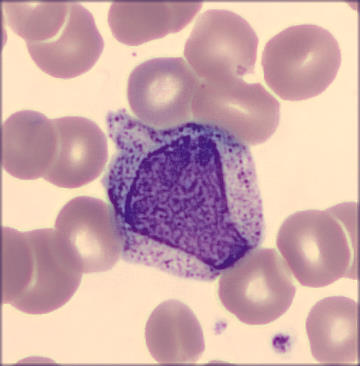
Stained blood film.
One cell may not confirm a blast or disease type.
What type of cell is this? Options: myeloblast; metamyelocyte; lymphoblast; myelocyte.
The cell is a myelocyte.